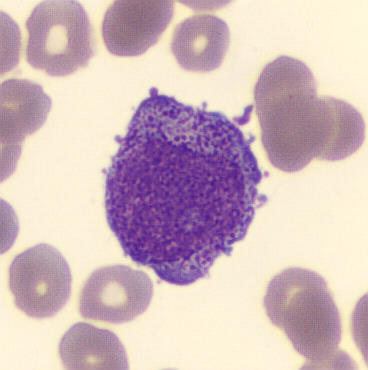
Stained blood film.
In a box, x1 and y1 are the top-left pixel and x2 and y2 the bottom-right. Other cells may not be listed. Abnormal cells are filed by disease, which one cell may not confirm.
x1=99 y1=89 x2=261 y2=289: acute promyelocytic leukemia (AML-M3) cell